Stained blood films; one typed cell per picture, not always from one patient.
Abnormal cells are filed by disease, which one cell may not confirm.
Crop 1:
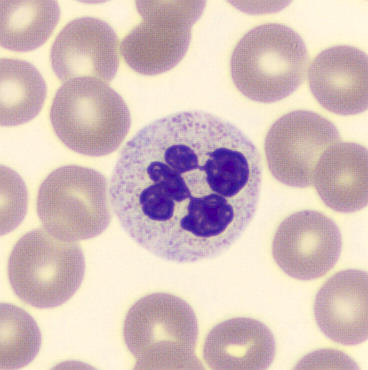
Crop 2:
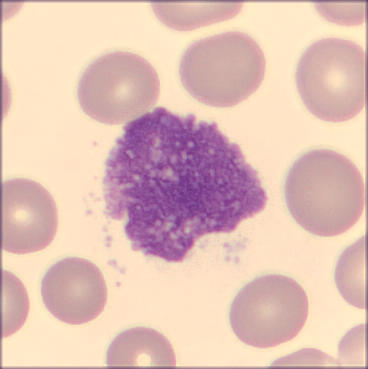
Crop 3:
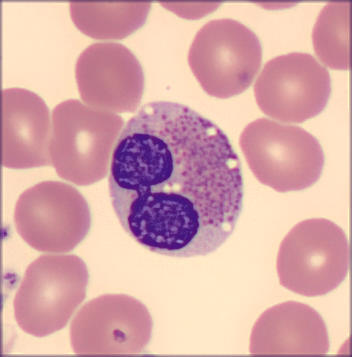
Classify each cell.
Crop 1: neutrophil
Crop 2: lysed cell
Crop 3: eosinophil